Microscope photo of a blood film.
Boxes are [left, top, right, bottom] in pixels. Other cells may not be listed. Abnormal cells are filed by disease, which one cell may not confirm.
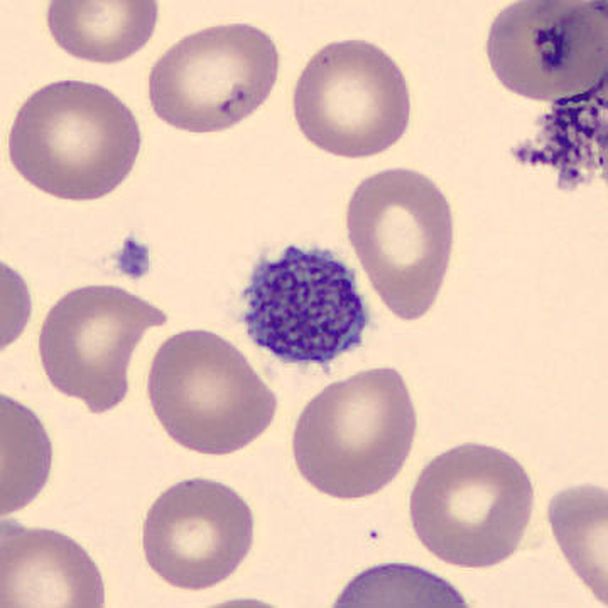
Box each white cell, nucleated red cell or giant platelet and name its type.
Giant platelet: [237, 245, 371, 366]